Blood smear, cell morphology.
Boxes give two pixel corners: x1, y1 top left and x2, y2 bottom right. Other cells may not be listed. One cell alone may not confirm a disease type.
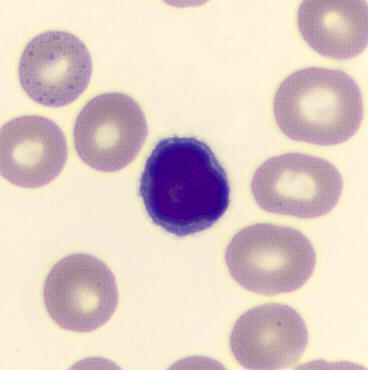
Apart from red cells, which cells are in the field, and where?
Lymphocyte: x1=137 y1=133 x2=232 y2=238